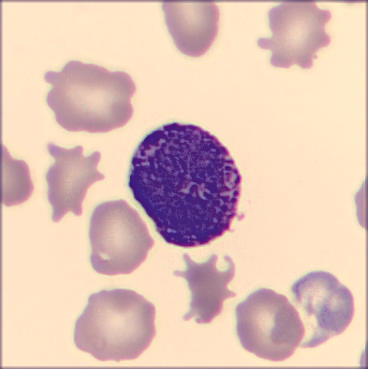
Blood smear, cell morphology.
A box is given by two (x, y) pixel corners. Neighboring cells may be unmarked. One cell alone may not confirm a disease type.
(127, 118)-(243, 248): basophil